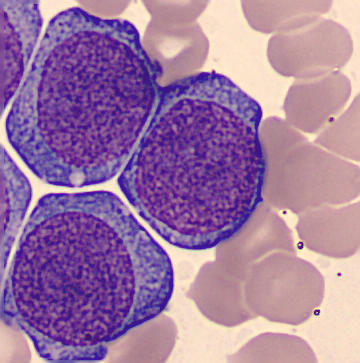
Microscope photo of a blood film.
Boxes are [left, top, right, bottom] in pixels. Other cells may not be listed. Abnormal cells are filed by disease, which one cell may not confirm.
3 cells are marked: monoblast (3).
[3, 191, 174, 361]: monoblast
[4, 5, 160, 190]: monoblast
[119, 69, 269, 252]: monoblast